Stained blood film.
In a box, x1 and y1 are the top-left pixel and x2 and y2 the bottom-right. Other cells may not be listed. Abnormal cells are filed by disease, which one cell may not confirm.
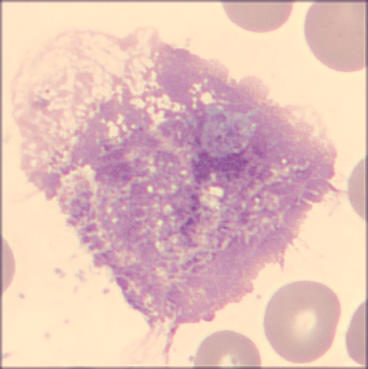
Lysed cell: x1=28 y1=38 x2=321 y2=316